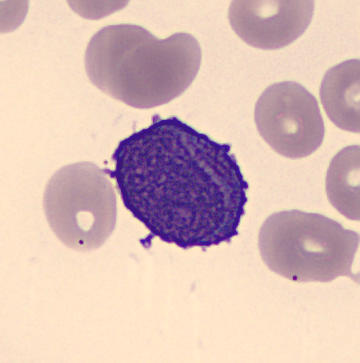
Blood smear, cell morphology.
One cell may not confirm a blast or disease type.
Acute promyelocytic leukemia (AML-M3) cell.